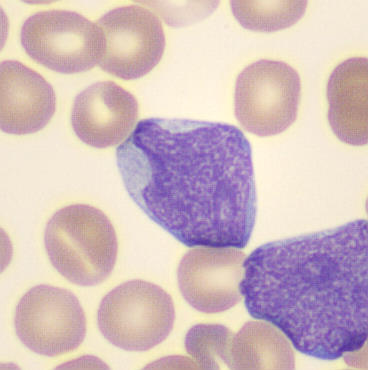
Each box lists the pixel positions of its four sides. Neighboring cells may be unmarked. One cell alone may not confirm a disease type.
Blood smear, cell morphology.
Undifferentiated blast: left=114, top=108, right=261, bottom=251
Undifferentiated blast: left=239, top=216, right=368, bottom=363